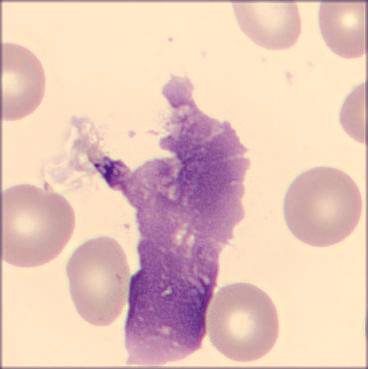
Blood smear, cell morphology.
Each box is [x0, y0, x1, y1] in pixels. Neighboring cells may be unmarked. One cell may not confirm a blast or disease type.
Lysed cell: [120, 79, 246, 369]